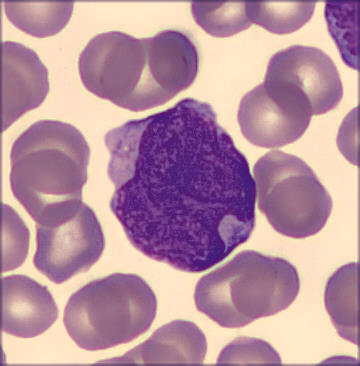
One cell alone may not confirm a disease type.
Blood smear, cell morphology.
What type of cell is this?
The cell is an acute promyelocytic leukemia (AML-M3) cell.